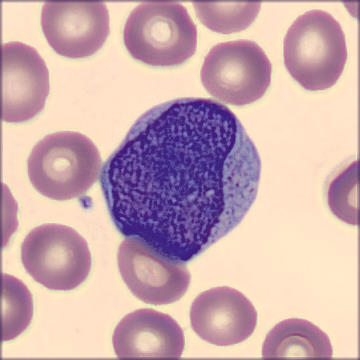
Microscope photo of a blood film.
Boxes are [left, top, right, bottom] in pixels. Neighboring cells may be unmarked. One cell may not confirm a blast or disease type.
[100, 96, 263, 263]: acute promyelocytic leukemia (AML-M3) cell